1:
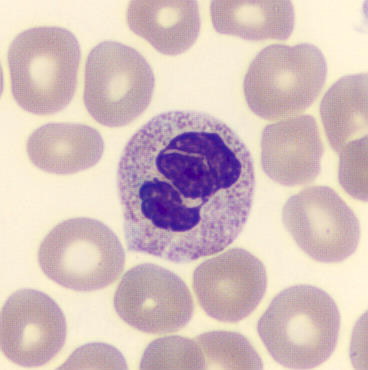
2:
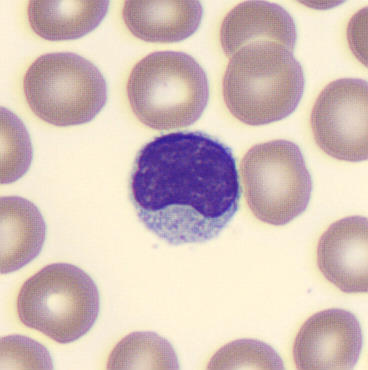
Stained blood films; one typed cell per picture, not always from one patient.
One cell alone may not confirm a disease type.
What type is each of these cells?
1: neutrophil
2: large granular lymphocyte